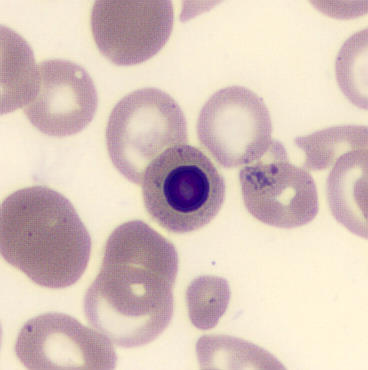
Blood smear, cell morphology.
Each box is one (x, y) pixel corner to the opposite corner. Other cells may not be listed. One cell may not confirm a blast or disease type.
Erythroblast: (141, 143) to (226, 233)